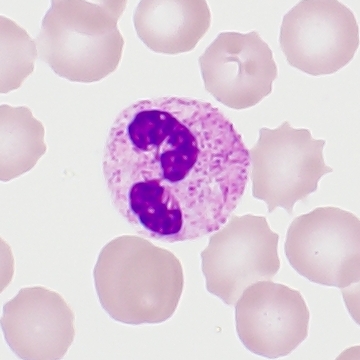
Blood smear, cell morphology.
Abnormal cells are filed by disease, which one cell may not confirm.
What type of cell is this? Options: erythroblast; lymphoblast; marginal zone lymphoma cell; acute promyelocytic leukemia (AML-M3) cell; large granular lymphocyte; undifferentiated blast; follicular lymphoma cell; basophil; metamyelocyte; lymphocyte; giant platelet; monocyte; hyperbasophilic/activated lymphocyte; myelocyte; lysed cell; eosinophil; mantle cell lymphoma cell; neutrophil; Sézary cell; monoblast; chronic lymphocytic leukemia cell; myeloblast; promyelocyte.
Neutrophil.